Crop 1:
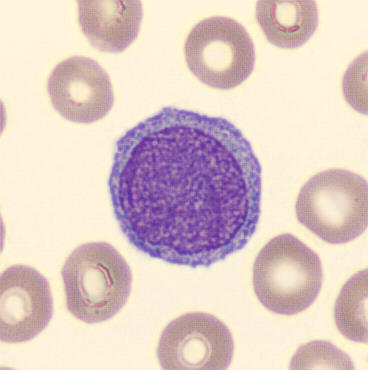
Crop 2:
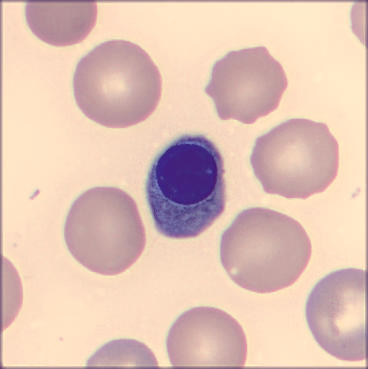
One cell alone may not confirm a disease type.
Cells from blood smears; they may come from different patients.
Crop 1: monoblast
Crop 2: erythroblast